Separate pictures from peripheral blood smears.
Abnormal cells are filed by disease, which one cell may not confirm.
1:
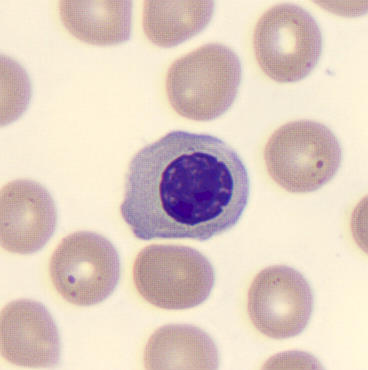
Erythroblast.
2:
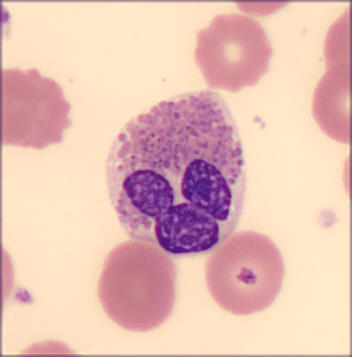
Eosinophil.
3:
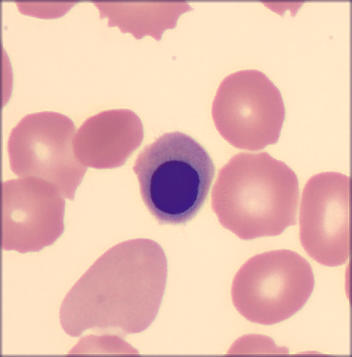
Erythroblast.